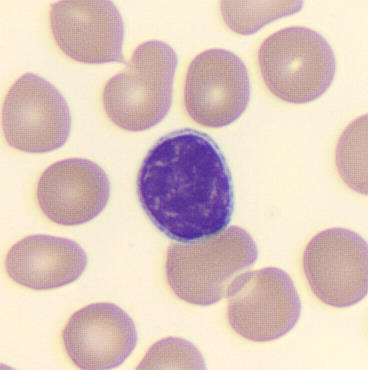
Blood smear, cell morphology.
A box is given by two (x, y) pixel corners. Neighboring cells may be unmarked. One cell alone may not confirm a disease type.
Chronic lymphocytic leukemia cell: (134, 125)-(238, 242)